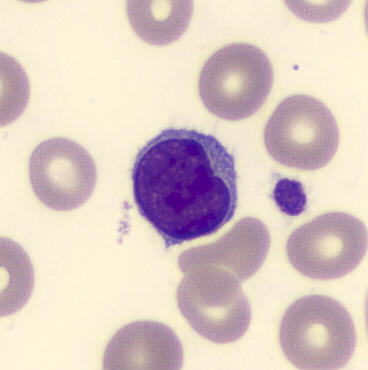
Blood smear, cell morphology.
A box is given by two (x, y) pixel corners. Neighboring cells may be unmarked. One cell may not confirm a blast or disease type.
(129, 124)-(240, 246): lymphocyte